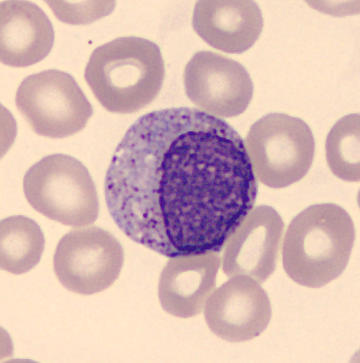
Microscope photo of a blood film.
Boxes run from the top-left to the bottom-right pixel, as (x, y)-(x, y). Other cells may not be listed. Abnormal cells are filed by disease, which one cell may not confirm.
Myelocyte: (101, 102)-(256, 259)